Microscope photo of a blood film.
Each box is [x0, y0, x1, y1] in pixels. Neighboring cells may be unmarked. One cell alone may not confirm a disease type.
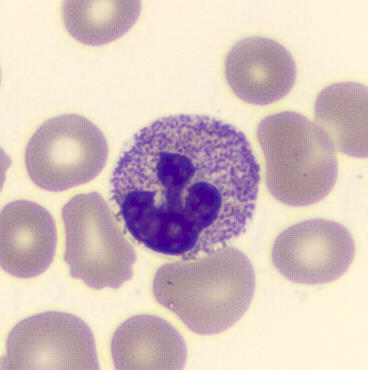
[108, 107, 263, 258]: neutrophil